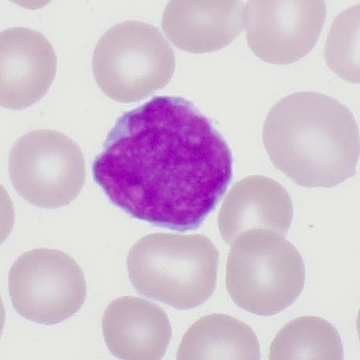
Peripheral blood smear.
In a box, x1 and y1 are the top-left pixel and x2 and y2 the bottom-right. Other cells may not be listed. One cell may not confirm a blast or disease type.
Follicular lymphoma cell: x1=87 y1=93 x2=235 y2=234